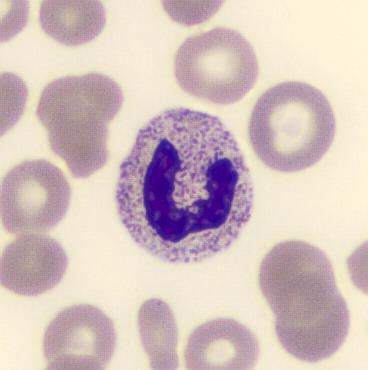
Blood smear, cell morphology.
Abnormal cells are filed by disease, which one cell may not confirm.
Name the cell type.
The cell is a neutrophil.